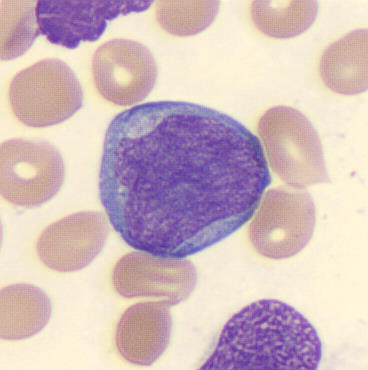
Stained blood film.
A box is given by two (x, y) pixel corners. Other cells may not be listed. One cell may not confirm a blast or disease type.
Myeloblast: (95, 94)-(272, 263)